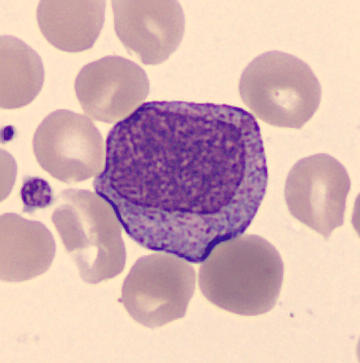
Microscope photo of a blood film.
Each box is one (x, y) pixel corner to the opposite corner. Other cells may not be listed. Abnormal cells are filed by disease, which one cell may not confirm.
(93, 96) to (270, 263): promyelocyte